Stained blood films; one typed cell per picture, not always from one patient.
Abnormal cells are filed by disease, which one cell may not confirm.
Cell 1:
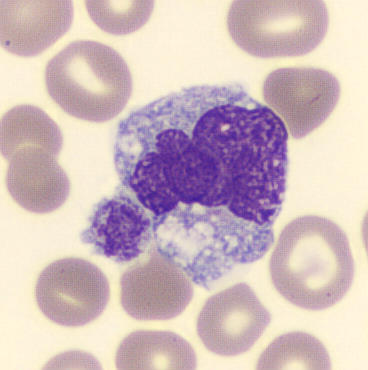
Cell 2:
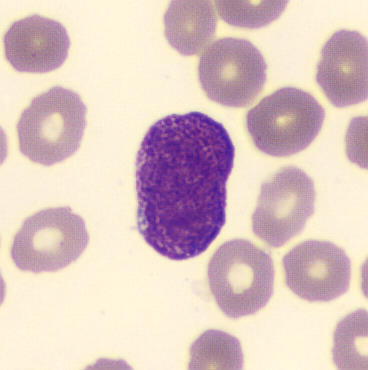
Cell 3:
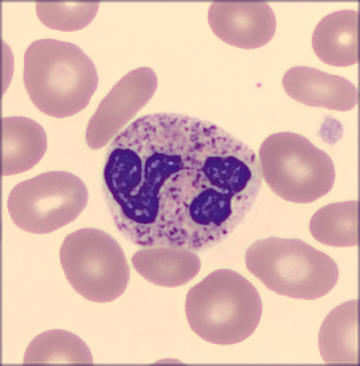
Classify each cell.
Cell 1: monocyte
Cell 2: acute promyelocytic leukemia (AML-M3) cell
Cell 3: neutrophil